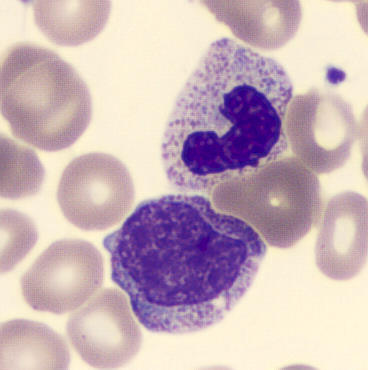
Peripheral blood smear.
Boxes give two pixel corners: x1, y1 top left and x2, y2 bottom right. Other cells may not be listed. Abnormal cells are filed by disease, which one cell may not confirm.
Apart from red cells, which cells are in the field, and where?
Myelocyte: x1=103 y1=191 x2=266 y2=335
Neutrophil: x1=122 y1=16 x2=299 y2=195